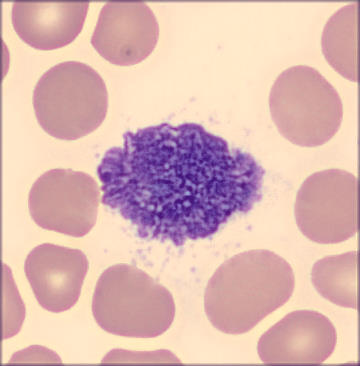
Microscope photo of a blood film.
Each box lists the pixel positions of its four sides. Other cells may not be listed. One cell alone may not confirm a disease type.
left=95, top=115, right=262, bottom=248: lysed cell